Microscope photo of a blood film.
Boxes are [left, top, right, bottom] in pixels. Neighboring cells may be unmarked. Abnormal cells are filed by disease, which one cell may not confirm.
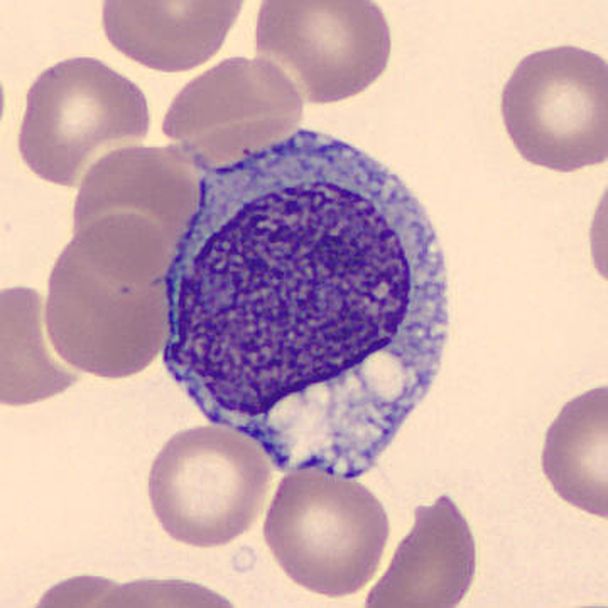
Monoblast: [160, 123, 454, 480]